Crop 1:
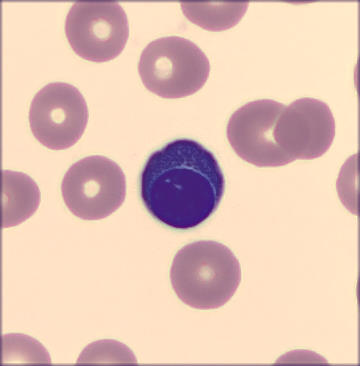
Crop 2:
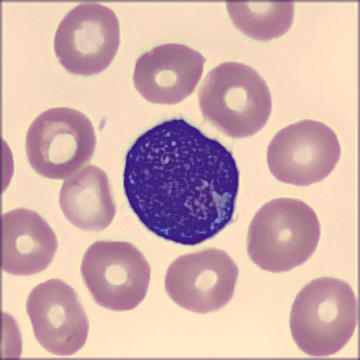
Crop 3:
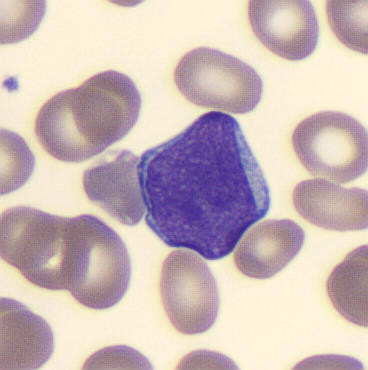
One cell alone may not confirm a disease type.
Stained blood films; one typed cell per picture, not always from one patient.
Crop 1: erythroblast
Crop 2: undifferentiated blast
Crop 3: undifferentiated blast